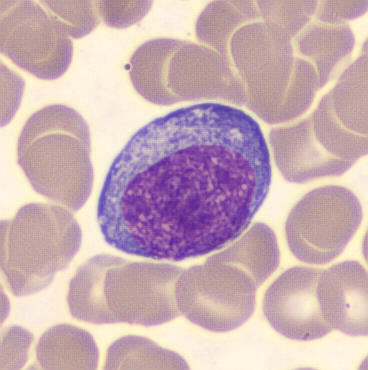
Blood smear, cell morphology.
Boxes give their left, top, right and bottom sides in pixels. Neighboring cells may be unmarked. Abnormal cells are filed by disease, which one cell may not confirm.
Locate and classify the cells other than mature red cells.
Hyperbasophilic/activated lymphocyte: left=93, top=98, right=276, bottom=264